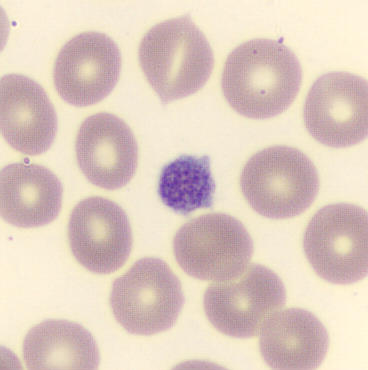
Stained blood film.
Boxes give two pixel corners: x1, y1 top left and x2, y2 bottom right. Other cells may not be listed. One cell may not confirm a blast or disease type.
Giant platelet: x1=154 y1=152 x2=218 y2=213